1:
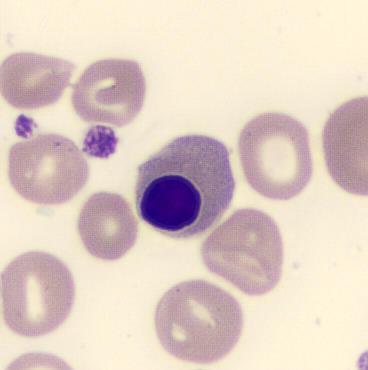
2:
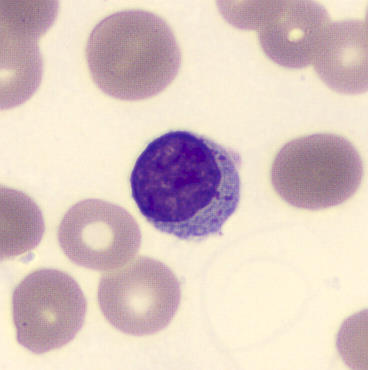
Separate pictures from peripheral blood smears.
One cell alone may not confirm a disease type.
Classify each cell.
1: erythroblast
2: large granular lymphocyte